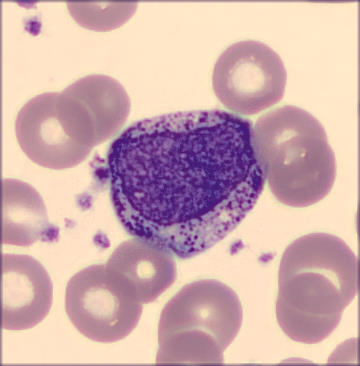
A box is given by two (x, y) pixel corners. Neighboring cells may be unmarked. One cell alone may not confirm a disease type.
Blood smear, cell morphology.
(108, 107)-(266, 259): myelocyte